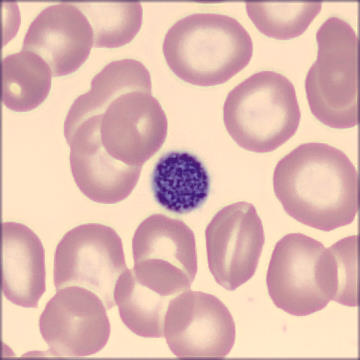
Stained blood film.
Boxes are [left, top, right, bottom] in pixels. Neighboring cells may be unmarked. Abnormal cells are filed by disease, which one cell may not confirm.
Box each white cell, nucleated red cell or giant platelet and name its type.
Giant platelet: [149, 150, 211, 214]